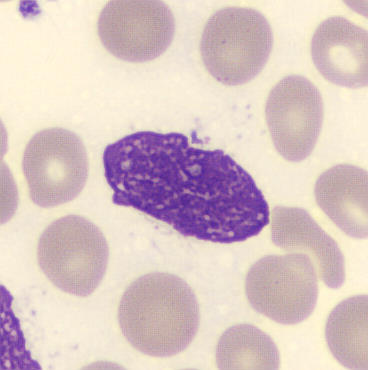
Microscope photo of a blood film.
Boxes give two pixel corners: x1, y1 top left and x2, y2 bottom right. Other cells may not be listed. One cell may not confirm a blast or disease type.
Lysed cell: x1=100 y1=127 x2=270 y2=246